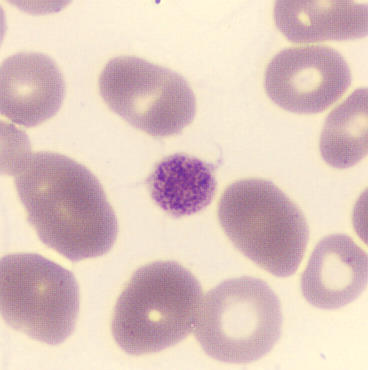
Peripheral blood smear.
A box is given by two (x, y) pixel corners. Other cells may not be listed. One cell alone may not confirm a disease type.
(129, 142)-(221, 219): giant platelet